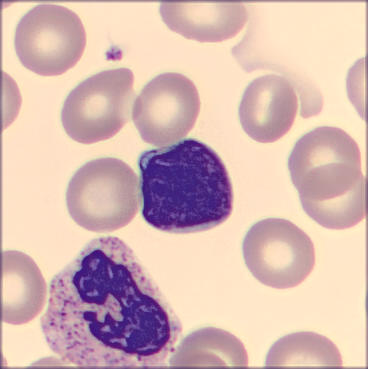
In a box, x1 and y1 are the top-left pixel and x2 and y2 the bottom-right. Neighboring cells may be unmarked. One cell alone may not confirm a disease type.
Microscope photo of a blood film.
Neutrophil: x1=39 y1=234 x2=181 y2=369
Chronic lymphocytic leukemia cell: x1=136 y1=136 x2=234 y2=234